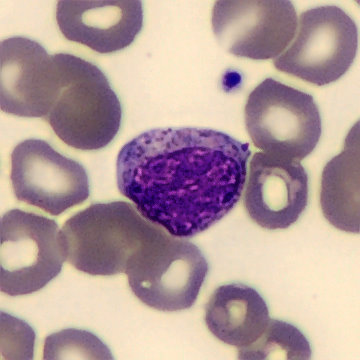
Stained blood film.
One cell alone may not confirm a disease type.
Cell type: myelocyte.